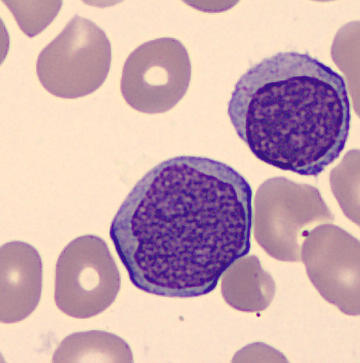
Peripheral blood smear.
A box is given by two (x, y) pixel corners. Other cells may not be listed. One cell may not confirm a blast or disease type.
Myeloblast: (109, 153)-(253, 300)
Lymphocyte: (227, 49)-(351, 178)